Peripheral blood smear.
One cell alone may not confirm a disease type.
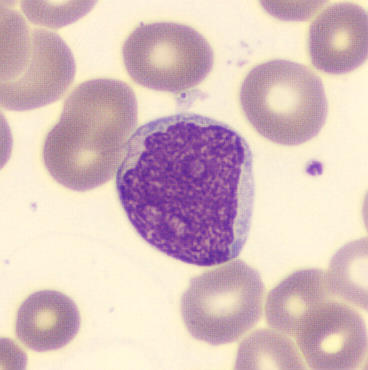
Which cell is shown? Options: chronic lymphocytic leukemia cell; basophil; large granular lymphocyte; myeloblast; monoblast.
Monoblast or myeloblast (labeled differently on repeated readings).